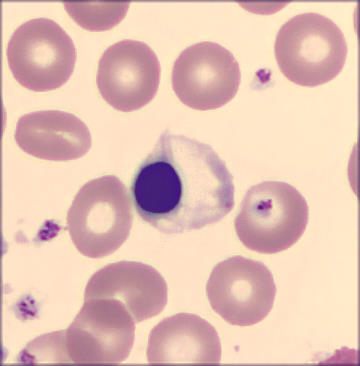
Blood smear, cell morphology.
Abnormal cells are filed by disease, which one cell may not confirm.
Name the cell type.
Erythroblast.